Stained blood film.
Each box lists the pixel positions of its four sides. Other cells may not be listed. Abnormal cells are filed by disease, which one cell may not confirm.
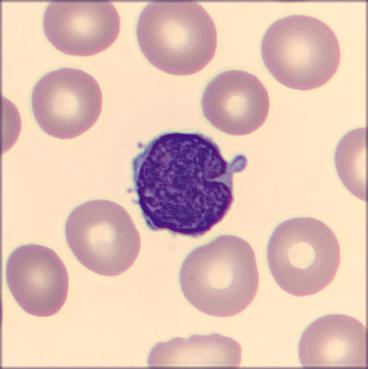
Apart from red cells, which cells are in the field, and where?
Follicular lymphoma cell: left=130, top=128, right=235, bottom=239